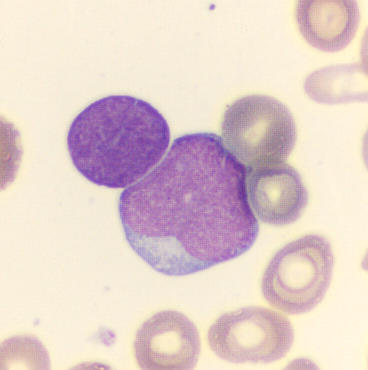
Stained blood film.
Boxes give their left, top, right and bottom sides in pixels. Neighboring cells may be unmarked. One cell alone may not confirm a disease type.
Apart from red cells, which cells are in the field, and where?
Lymphoblast: left=65, top=90, right=170, bottom=190
Lymphoblast: left=116, top=131, right=262, bottom=279